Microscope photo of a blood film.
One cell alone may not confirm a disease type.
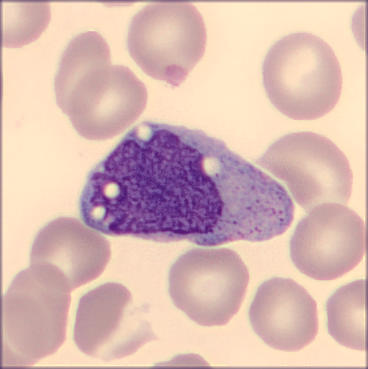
Monocyte.